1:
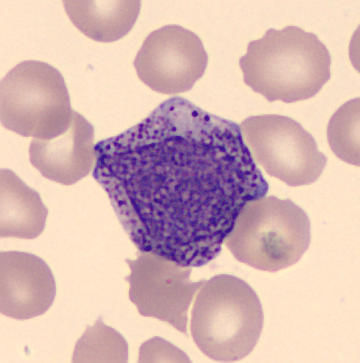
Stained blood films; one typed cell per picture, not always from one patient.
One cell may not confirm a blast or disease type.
Promyelocyte.
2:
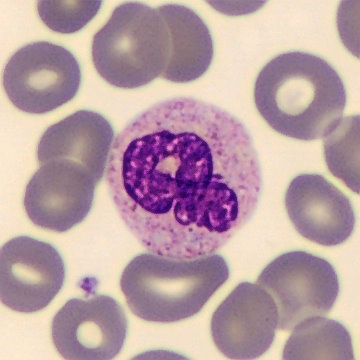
Neutrophil.